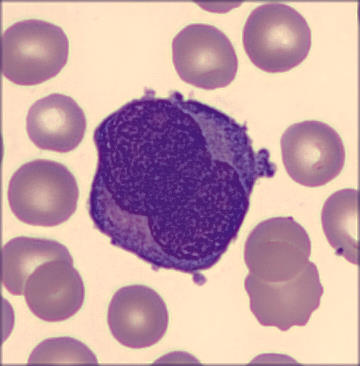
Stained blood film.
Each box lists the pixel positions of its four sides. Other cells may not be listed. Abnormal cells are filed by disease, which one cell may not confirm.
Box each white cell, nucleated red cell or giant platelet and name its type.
Acute promyelocytic leukemia (AML-M3) cell: left=86, top=88, right=256, bottom=275